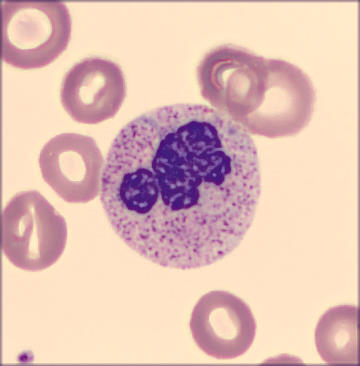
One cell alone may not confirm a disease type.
Blood smear, cell morphology.
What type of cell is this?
Neutrophil.